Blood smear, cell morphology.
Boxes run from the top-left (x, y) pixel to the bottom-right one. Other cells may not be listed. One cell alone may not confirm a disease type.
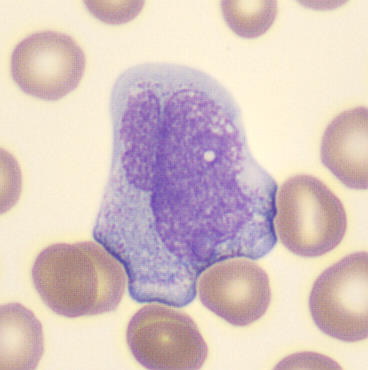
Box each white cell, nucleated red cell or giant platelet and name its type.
Monocyte: (89, 49) to (281, 312)